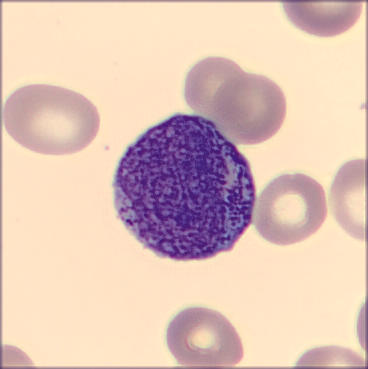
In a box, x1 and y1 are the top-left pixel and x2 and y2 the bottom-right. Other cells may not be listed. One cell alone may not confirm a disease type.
Blood smear, cell morphology.
x1=110 y1=112 x2=257 y2=263: acute promyelocytic leukemia (AML-M3) cell